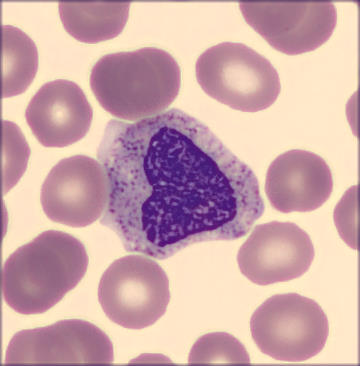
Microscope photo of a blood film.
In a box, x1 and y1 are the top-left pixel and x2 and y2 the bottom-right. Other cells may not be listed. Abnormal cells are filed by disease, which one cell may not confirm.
Metamyelocyte: x1=94 y1=108 x2=260 y2=261